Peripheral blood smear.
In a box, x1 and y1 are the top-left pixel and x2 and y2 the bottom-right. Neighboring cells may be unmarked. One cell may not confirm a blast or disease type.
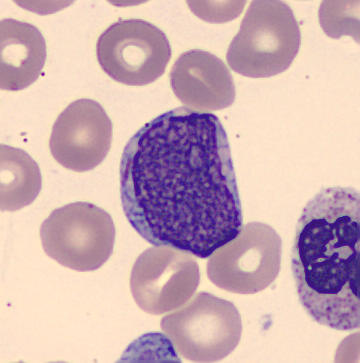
x1=118 y1=106 x2=245 y2=258: myeloblast